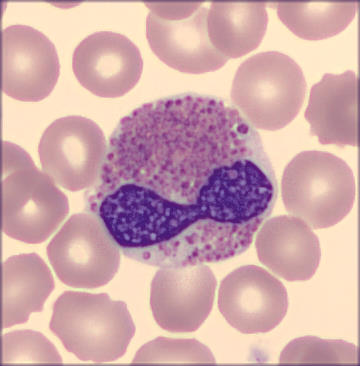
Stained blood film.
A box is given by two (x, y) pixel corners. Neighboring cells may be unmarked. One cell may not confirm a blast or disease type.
Eosinophil: (86, 88)-(277, 270)